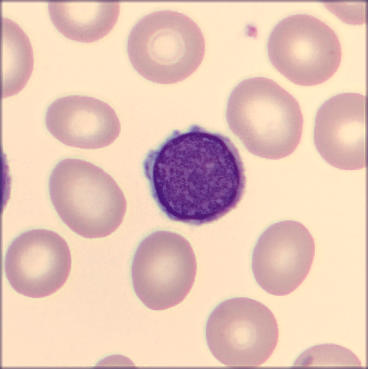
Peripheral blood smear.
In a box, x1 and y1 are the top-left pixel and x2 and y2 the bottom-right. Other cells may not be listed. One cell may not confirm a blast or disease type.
x1=142 y1=123 x2=244 y2=225: marginal zone lymphoma cell